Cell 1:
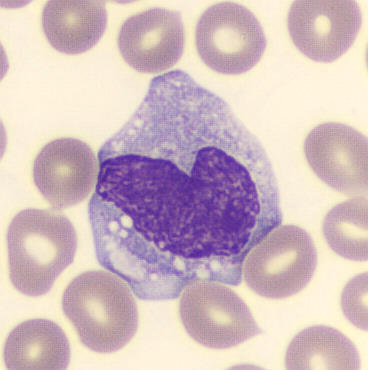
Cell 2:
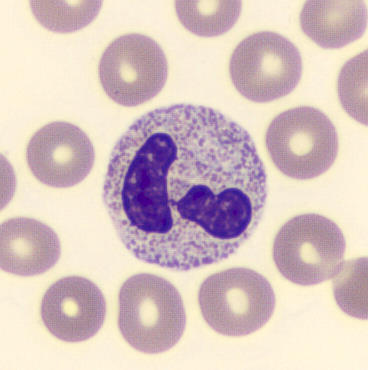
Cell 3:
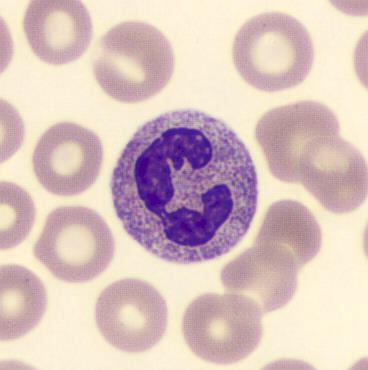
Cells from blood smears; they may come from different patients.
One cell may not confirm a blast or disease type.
Cell 1: monocyte
Cell 2: neutrophil
Cell 3: neutrophil